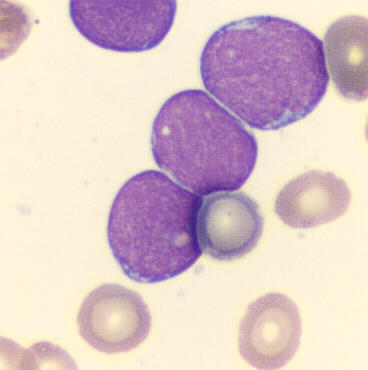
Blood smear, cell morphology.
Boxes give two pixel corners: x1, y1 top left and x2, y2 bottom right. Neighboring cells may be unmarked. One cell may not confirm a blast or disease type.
3 cells are marked: lymphoblast (3).
x1=104 y1=167 x2=206 y2=286: lymphoblast
x1=148 y1=87 x2=260 y2=195: lymphoblast
x1=198 y1=11 x2=330 y2=132: lymphoblast